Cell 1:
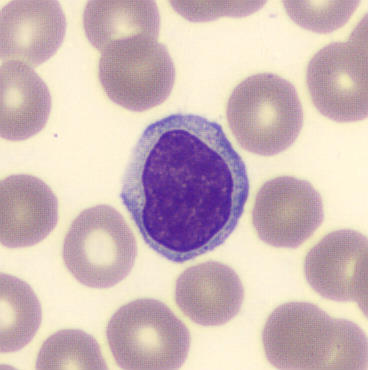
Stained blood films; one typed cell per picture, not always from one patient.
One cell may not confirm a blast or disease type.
Hyperbasophilic/activated lymphocyte.
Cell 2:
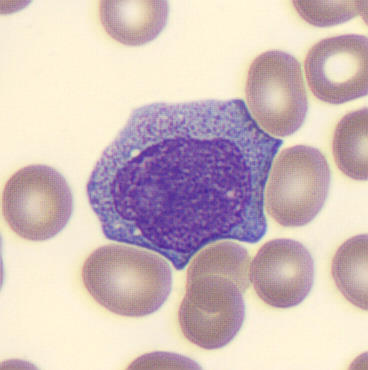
Myeloblast.
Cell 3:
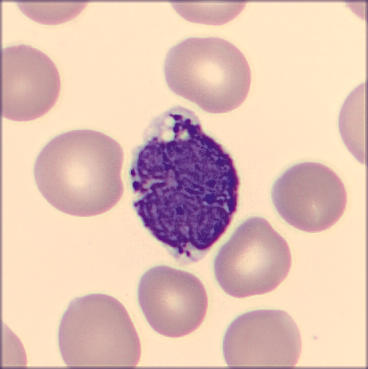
Basophil.